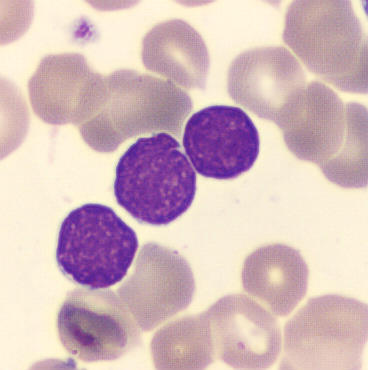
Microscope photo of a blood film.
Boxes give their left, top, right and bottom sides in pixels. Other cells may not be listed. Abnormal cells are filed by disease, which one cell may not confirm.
3 cells are marked: follicular lymphoma cell (3).
left=53, top=201, right=140, bottom=288: follicular lymphoma cell
left=110, top=130, right=198, bottom=225: follicular lymphoma cell
left=182, top=104, right=261, bottom=179: follicular lymphoma cell